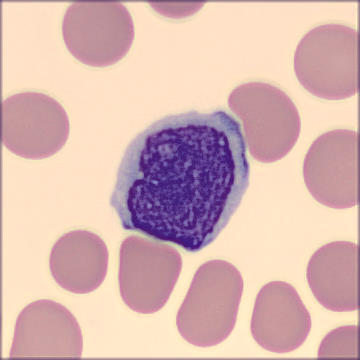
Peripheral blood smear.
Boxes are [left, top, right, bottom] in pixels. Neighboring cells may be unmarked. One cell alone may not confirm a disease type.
Chronic lymphocytic leukemia cell: [111, 108, 250, 254]